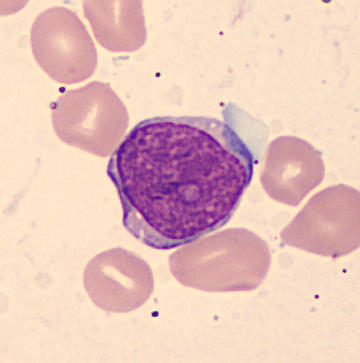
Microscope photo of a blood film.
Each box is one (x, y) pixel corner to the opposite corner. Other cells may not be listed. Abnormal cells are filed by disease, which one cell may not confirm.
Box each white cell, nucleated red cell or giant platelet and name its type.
Lymphoblast: (106, 114) to (254, 253)